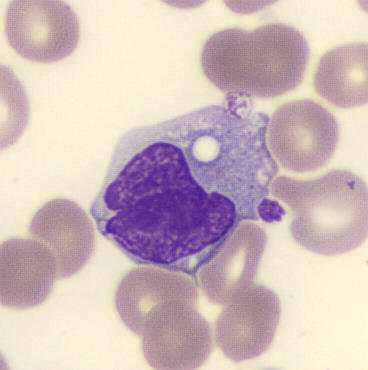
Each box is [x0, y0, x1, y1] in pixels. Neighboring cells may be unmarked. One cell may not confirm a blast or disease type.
Stained blood film.
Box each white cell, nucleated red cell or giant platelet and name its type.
Monocyte: [87, 101, 279, 276]